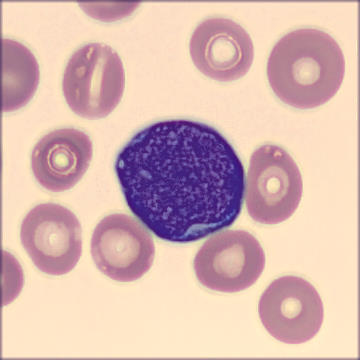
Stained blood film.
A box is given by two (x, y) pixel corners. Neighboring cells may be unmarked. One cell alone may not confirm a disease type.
(113, 114)-(247, 245): lymphoblast